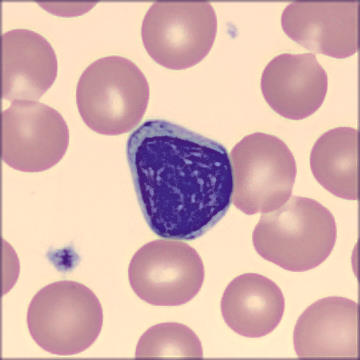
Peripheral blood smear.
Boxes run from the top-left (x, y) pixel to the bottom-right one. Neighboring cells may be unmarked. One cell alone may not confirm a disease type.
(127, 117) to (233, 239): chronic lymphocytic leukemia cell